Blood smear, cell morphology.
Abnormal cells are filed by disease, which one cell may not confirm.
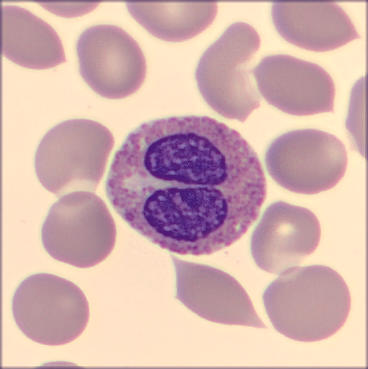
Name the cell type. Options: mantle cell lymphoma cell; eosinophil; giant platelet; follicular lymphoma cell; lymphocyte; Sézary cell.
The cell is an eosinophil.